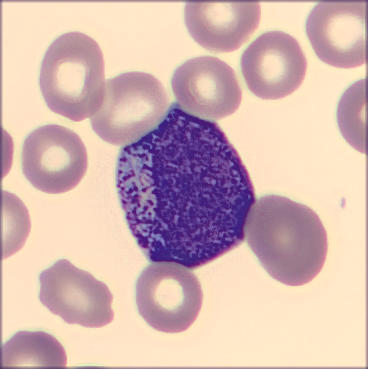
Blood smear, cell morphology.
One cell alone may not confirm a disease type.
The cell is a myelocyte.